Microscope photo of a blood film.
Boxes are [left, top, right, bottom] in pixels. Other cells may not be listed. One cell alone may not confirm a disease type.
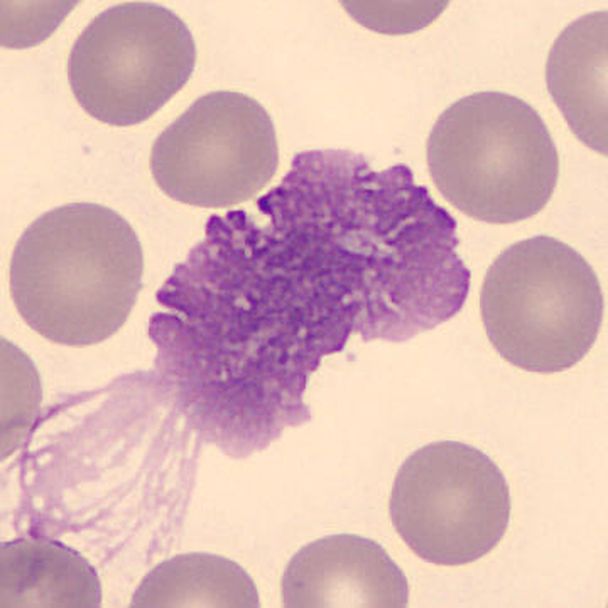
[149, 143, 474, 458]: lysed cell